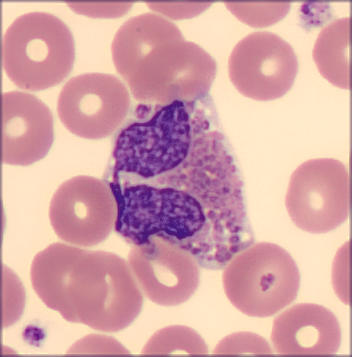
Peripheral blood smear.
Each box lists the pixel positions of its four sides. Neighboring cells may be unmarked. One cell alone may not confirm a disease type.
Eosinophil: left=102, top=92, right=252, bottom=271